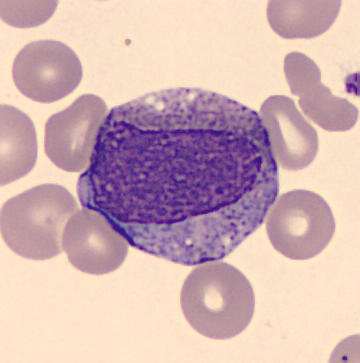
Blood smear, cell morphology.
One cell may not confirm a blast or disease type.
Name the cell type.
This is a promyelocyte.